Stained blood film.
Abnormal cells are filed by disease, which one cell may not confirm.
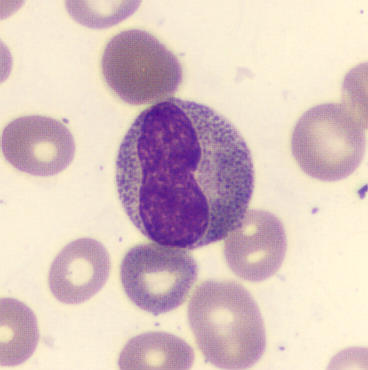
Metamyelocyte.